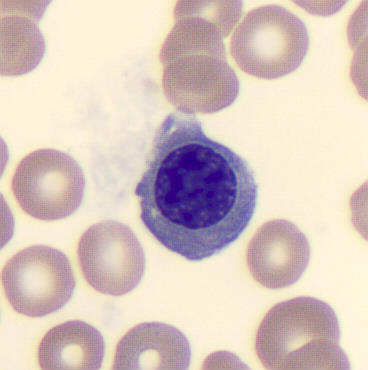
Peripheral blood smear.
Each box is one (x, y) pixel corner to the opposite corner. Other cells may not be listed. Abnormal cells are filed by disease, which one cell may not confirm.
(132, 109) to (261, 263): erythroblast